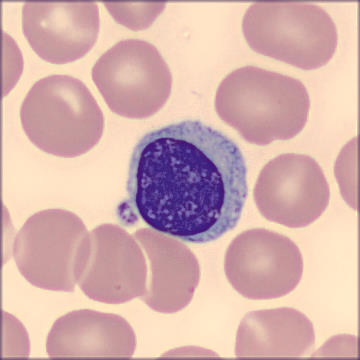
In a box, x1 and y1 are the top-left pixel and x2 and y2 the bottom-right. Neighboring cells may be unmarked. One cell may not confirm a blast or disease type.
Peripheral blood smear.
Large granular lymphocyte: x1=126 y1=117 x2=250 y2=244